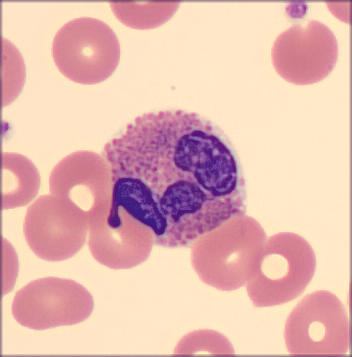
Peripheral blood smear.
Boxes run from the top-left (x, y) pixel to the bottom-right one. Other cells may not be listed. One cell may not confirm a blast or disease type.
Eosinophil: (103, 105) to (247, 249)